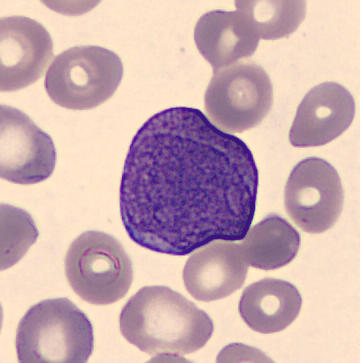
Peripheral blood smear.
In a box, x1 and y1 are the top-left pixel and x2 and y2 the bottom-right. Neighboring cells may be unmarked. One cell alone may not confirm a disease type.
Acute promyelocytic leukemia (AML-M3) cell: x1=115 y1=105 x2=260 y2=258